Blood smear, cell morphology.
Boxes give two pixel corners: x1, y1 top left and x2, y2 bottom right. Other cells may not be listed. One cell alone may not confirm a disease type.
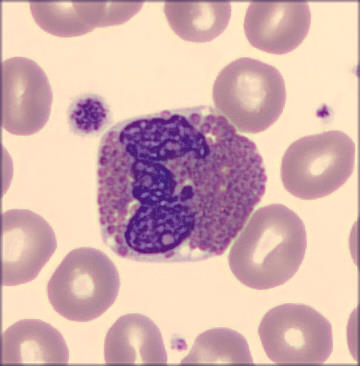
Eosinophil: x1=92 y1=104 x2=266 y2=264